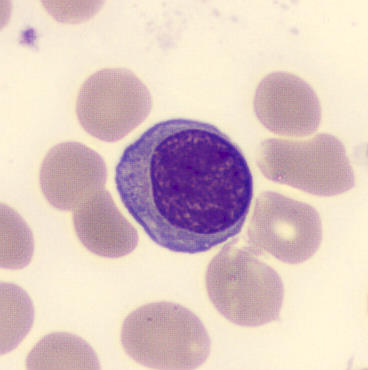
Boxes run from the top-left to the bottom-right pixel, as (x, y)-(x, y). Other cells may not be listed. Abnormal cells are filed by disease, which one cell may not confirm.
Microscope photo of a blood film.
Hyperbasophilic/activated lymphocyte: (113, 116)-(256, 257)